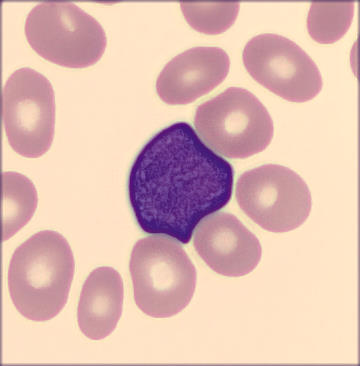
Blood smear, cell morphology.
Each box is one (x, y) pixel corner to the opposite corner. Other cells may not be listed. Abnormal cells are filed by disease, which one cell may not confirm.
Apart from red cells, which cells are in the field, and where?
Lymphoblast: (125, 120) to (235, 244)